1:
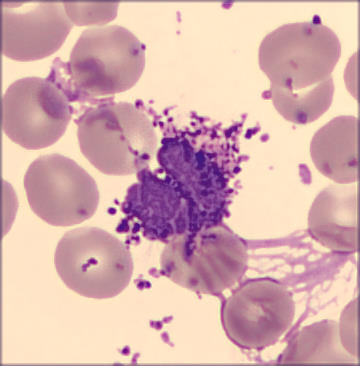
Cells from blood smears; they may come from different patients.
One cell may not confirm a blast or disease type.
Lysed cell.
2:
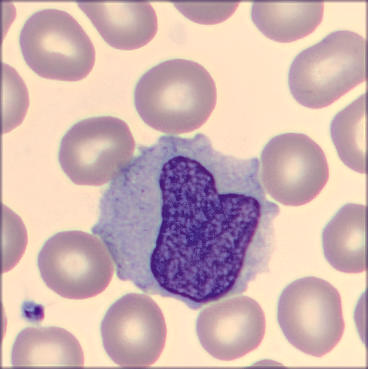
Monocyte.